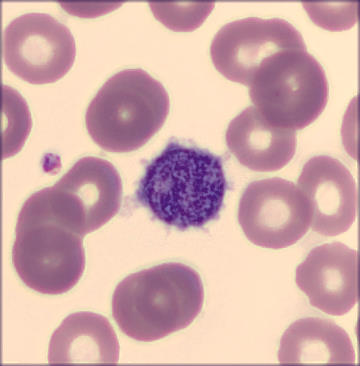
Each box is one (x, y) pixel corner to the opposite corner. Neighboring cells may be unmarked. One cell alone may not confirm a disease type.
Peripheral blood smear.
Giant platelet: (136, 137) to (229, 232)